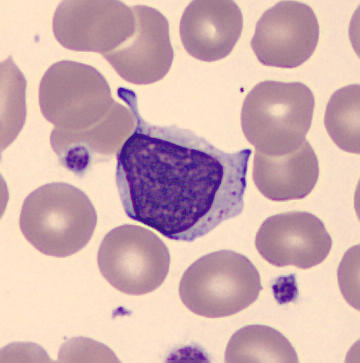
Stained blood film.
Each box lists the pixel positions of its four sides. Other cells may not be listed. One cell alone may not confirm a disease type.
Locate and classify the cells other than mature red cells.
Large granular lymphocyte: left=114, top=121, right=248, bottom=243
Large granular lymphocyte: left=155, top=343, right=217, bottom=362